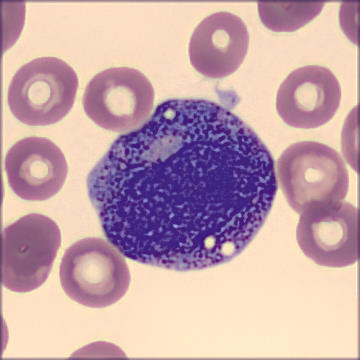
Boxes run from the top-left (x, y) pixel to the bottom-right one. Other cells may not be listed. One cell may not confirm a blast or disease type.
Stained blood film.
(85, 95) to (281, 272): promyelocyte